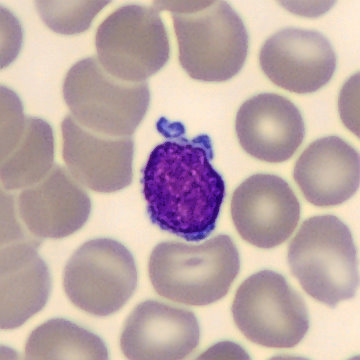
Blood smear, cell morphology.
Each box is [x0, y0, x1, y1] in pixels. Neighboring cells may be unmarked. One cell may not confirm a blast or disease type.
[138, 116, 226, 244]: lymphocyte